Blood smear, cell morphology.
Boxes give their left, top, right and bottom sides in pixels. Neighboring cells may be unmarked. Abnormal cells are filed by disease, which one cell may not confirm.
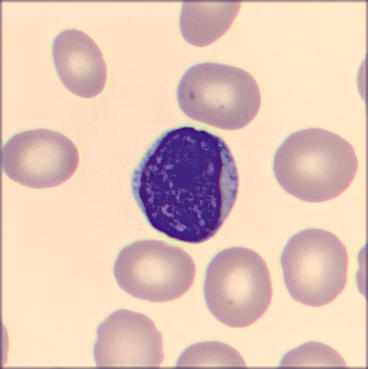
left=130, top=123, right=240, bottom=244: chronic lymphocytic leukemia cell